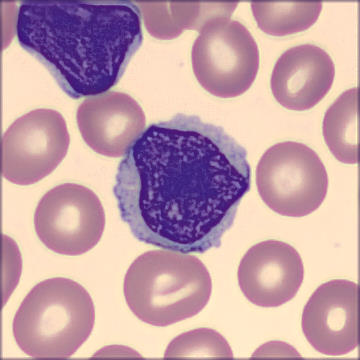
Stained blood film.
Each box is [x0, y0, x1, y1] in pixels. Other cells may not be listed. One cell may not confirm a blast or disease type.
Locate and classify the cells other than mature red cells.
Chronic lymphocytic leukemia cell: [14, 0, 145, 97]
Chronic lymphocytic leukemia cell: [112, 113, 252, 256]